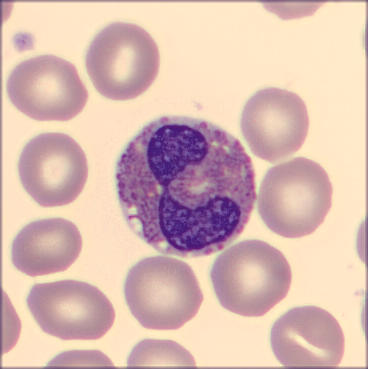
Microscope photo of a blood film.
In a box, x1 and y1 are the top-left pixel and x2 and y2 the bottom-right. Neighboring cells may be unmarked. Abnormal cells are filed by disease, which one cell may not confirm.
x1=113 y1=114 x2=257 y2=260: eosinophil